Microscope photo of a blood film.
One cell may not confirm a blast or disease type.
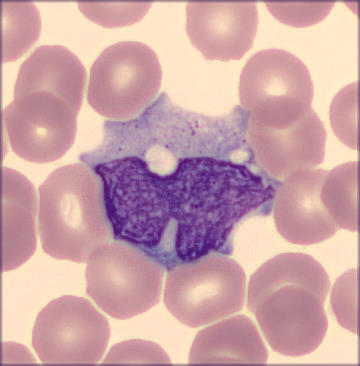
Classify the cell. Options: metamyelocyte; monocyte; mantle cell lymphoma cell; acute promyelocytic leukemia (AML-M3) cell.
Monocyte.